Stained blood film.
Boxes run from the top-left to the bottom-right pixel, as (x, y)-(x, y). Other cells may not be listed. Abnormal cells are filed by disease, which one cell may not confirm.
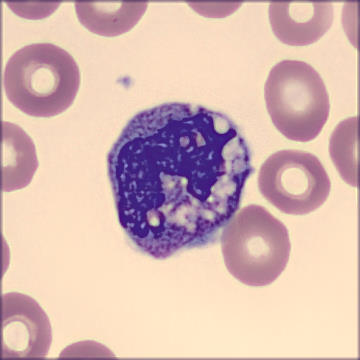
(104, 98)-(252, 260): monocyte